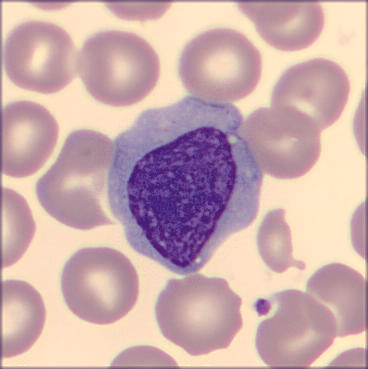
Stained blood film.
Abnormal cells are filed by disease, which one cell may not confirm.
Classified as a hyperbasophilic/activated lymphocyte.